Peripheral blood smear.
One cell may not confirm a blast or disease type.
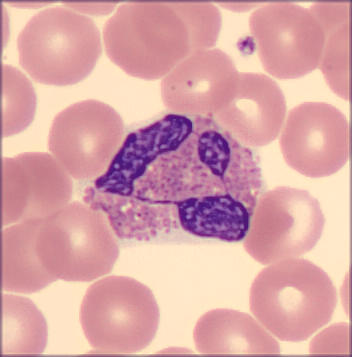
Eosinophil.